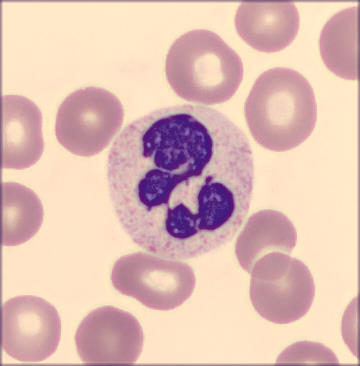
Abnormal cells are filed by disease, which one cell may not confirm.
Blood smear, cell morphology.
Cell type: neutrophil.